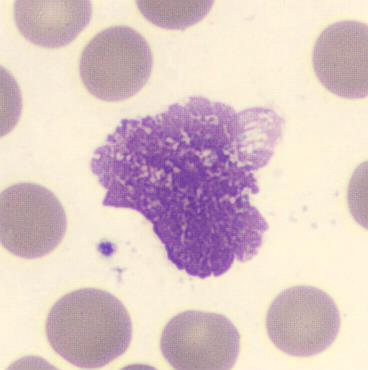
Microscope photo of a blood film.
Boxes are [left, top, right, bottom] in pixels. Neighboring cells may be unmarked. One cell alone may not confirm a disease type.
Lysed cell: [89, 92, 268, 284]